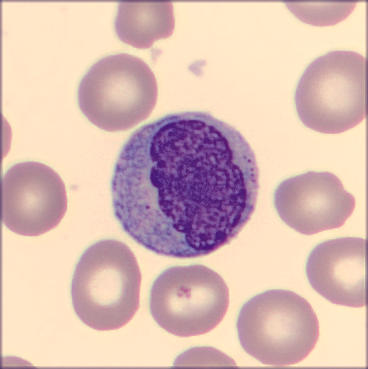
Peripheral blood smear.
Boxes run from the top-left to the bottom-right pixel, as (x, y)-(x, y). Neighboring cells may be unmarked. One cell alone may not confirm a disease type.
(107, 107)-(259, 258): monocyte